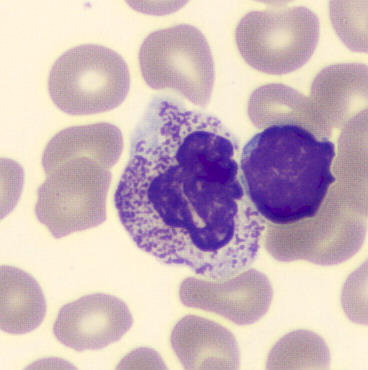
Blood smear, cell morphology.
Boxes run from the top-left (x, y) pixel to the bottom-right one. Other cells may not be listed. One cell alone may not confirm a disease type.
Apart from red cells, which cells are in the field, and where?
Neutrophil: (110, 99) to (262, 280)
Lymphocyte: (238, 117) to (336, 236)